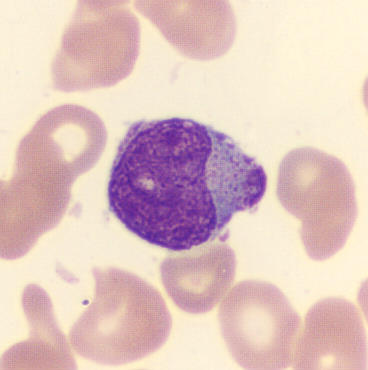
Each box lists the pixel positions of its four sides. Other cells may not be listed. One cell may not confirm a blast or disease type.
Peripheral blood smear.
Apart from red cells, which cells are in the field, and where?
Acute promyelocytic leukemia (AML-M3) cell: left=104, top=112, right=266, bottom=252